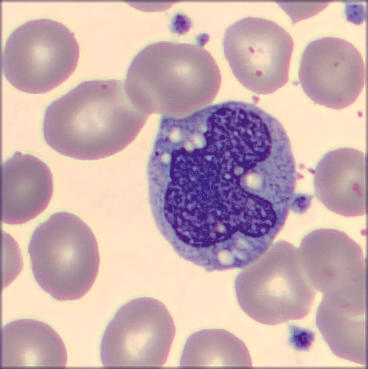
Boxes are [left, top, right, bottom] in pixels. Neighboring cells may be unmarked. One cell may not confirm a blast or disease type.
Microscope photo of a blood film.
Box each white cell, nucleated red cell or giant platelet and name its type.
Monocyte: [143, 100, 297, 271]